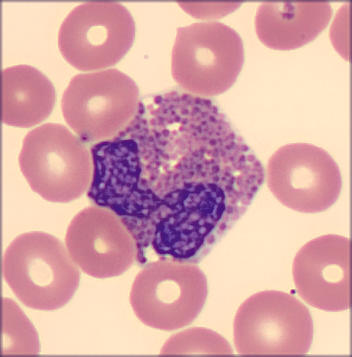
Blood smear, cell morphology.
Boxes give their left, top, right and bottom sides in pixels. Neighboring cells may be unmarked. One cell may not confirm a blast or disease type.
Eosinophil: left=86, top=87, right=261, bottom=267